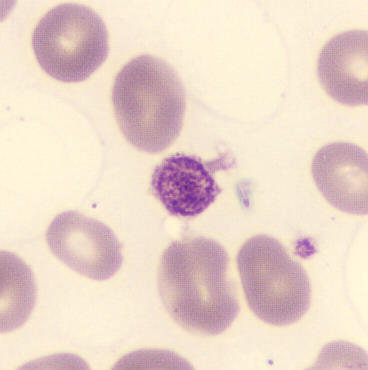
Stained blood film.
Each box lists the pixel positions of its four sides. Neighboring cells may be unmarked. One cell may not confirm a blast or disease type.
left=142, top=149, right=232, bottom=216: giant platelet